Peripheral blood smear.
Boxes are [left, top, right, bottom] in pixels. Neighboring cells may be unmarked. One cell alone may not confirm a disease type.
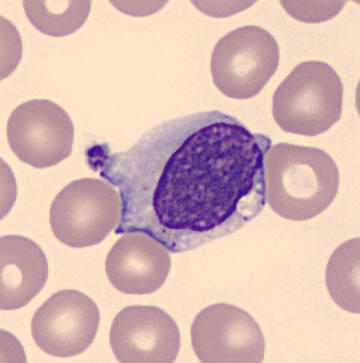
Hyperbasophilic/activated lymphocyte: [112, 107, 269, 255]